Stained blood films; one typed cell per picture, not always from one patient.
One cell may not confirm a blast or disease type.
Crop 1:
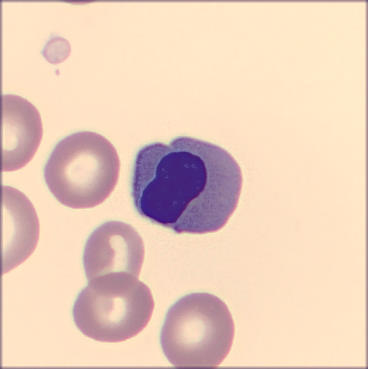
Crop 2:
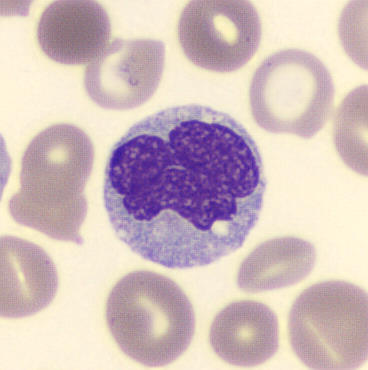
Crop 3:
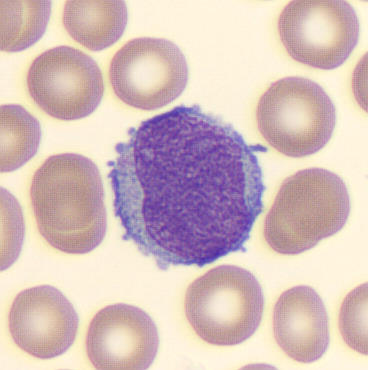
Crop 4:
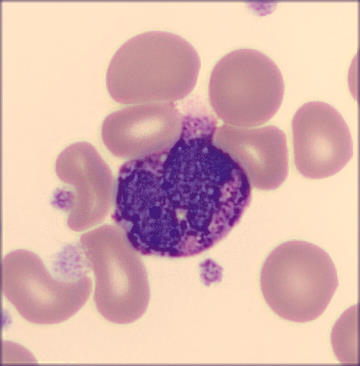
Crop 1: erythroblast
Crop 2: monocyte
Crop 3: mantle cell lymphoma cell
Crop 4: basophil